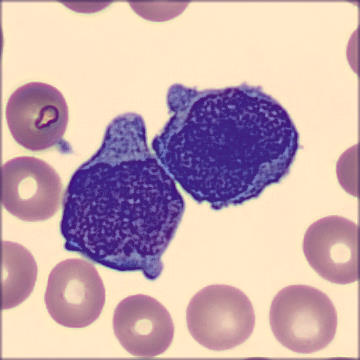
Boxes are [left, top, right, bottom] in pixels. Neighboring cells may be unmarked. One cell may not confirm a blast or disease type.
Peripheral blood smear.
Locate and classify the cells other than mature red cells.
Acute promyelocytic leukemia (AML-M3) cell: [57, 115, 186, 277]
Acute promyelocytic leukemia (AML-M3) cell: [151, 80, 301, 211]